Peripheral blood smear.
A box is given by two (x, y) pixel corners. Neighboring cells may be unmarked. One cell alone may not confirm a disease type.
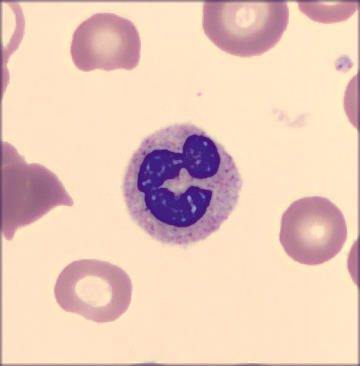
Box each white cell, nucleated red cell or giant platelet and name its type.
Neutrophil: (121, 121)-(242, 248)